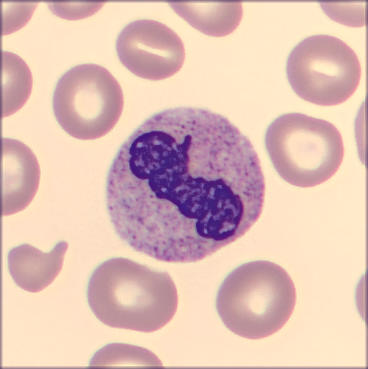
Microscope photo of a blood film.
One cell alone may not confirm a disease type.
Neutrophil.